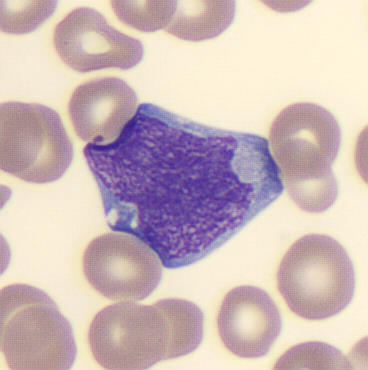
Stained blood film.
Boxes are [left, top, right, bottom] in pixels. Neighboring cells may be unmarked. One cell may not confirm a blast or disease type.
Undifferentiated blast: [81, 100, 287, 271]